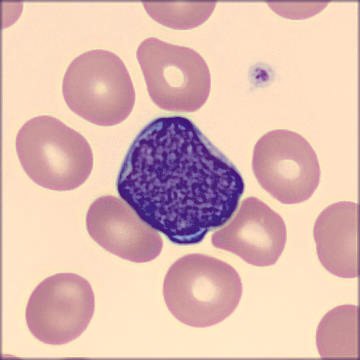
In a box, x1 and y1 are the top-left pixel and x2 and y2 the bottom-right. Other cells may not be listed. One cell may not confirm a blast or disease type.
Microscope photo of a blood film.
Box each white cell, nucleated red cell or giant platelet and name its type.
Undifferentiated blast: x1=116 y1=113 x2=243 y2=245